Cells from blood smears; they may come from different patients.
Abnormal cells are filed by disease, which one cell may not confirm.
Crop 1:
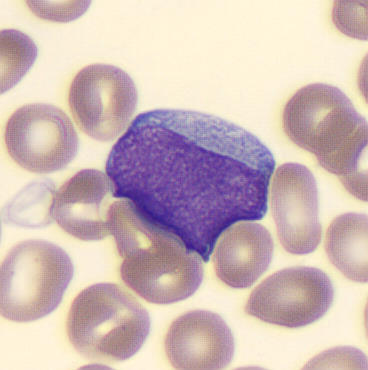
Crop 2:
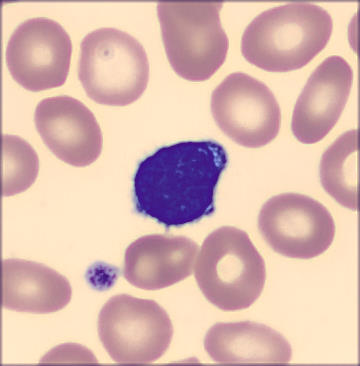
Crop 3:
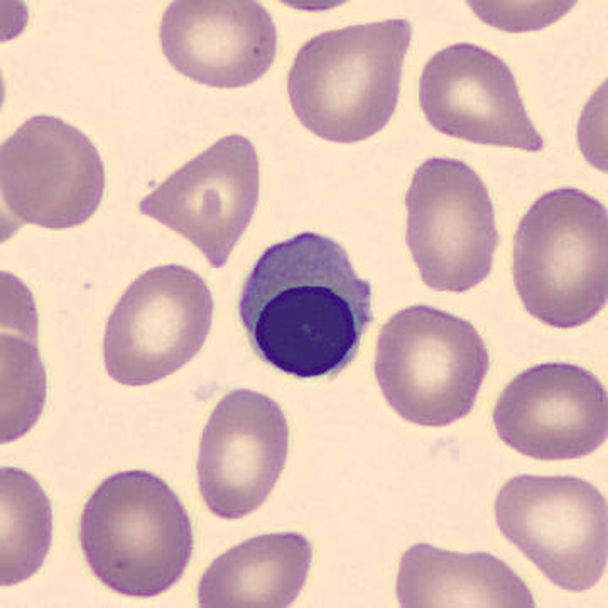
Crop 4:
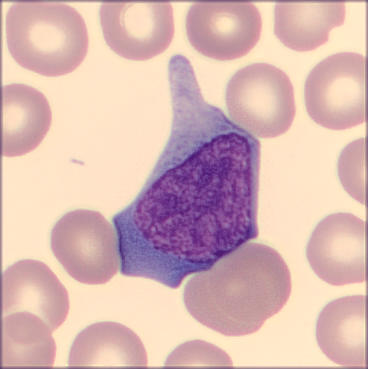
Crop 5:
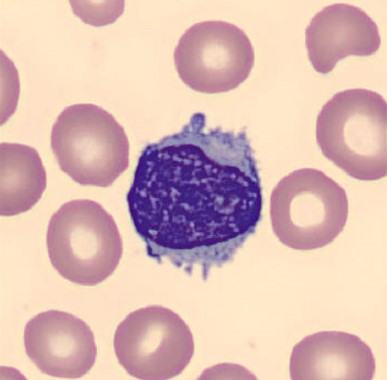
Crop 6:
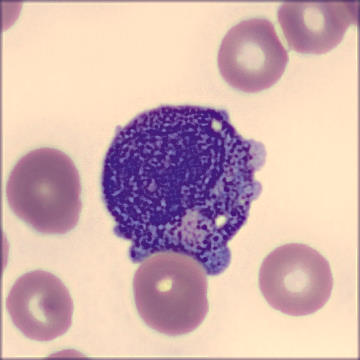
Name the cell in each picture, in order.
Crop 1: myeloblast
Crop 2: lymphocyte
Crop 3: erythroblast
Crop 4: hyperbasophilic/activated lymphocyte
Crop 5: lymphocyte
Crop 6: promyelocyte